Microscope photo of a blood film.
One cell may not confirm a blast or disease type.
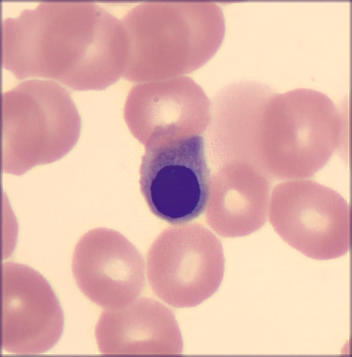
The cell is an erythroblast.